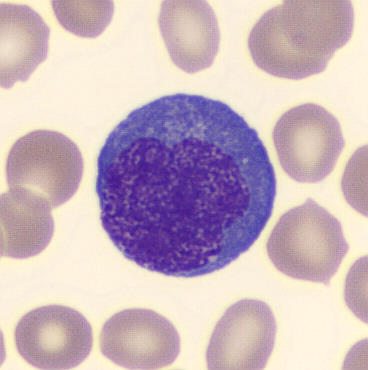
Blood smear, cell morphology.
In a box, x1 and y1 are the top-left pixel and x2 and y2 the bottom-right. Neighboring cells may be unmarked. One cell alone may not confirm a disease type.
Hyperbasophilic/activated lymphocyte: x1=92 y1=87 x2=279 y2=280